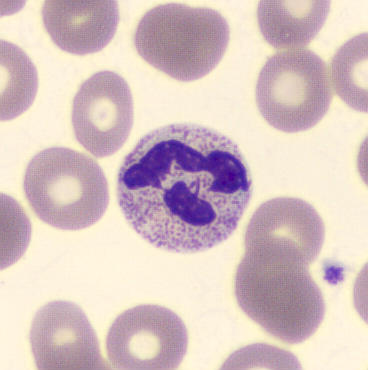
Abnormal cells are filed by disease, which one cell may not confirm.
Blood smear, cell morphology.
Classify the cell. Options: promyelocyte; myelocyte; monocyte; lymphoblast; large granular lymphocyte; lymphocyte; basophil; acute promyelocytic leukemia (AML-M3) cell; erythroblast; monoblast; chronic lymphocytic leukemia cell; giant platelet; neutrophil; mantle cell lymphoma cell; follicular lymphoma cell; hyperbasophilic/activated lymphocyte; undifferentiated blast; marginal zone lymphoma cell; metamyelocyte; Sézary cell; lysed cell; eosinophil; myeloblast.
Neutrophil.